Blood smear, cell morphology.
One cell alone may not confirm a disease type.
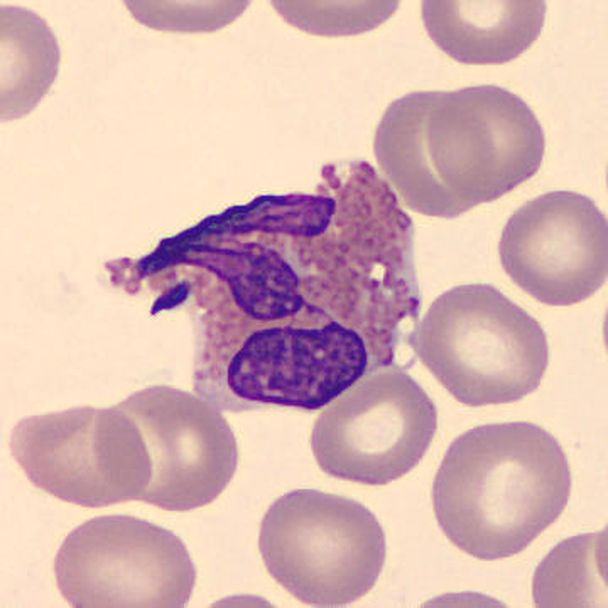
Cell type: eosinophil.